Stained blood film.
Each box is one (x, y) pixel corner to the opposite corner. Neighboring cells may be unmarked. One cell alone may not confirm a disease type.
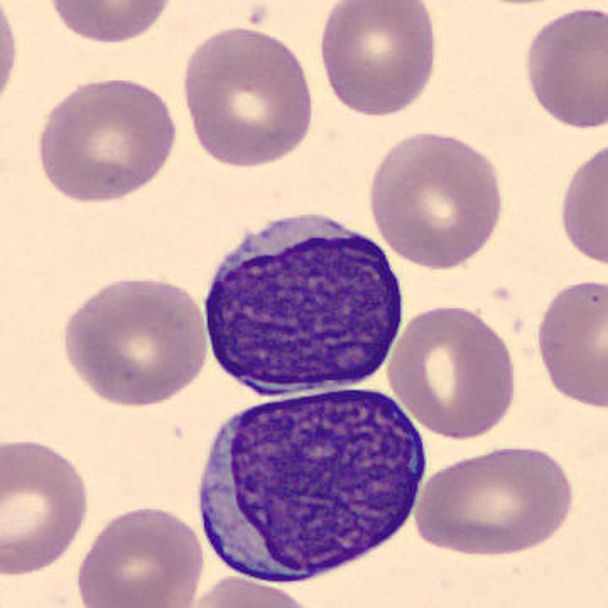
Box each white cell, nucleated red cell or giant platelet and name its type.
Marginal zone lymphoma cell: (198, 385) to (427, 581)
Marginal zone lymphoma cell: (207, 209) to (402, 399)